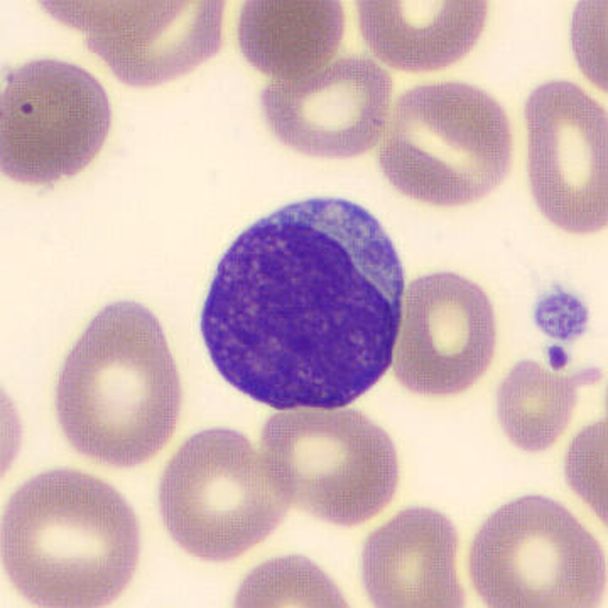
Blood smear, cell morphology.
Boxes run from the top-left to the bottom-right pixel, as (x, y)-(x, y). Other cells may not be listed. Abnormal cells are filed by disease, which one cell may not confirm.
(197, 191)-(409, 414): undifferentiated blast